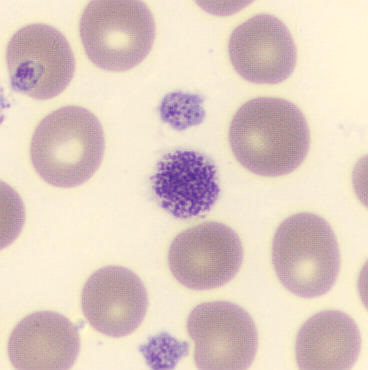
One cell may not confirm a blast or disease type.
Stained blood film.
Giant platelet.